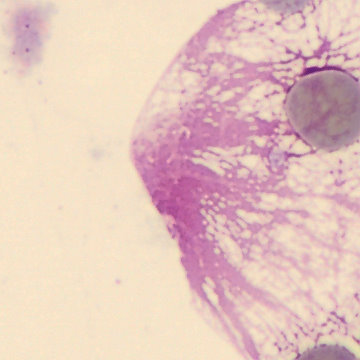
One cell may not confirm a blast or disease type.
Stained blood film.
Lysed cell.